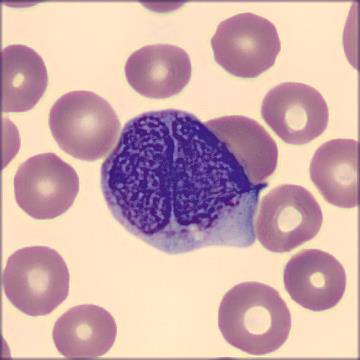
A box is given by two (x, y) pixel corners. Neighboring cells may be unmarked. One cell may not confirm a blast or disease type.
Stained blood film.
Acute promyelocytic leukemia (AML-M3) cell: (99, 107)-(256, 255)